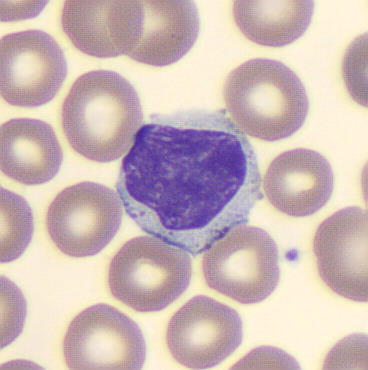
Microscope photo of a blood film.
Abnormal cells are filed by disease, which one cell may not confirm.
Large granular lymphocyte.